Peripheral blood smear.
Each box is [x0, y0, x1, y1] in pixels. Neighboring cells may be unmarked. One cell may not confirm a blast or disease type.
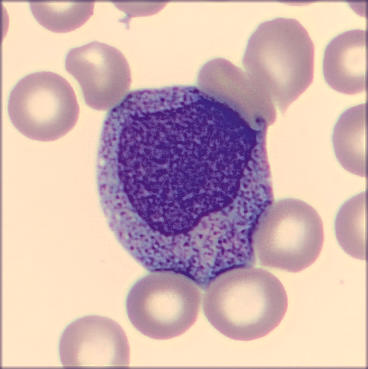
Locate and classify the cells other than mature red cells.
Promyelocyte: [92, 76, 272, 287]